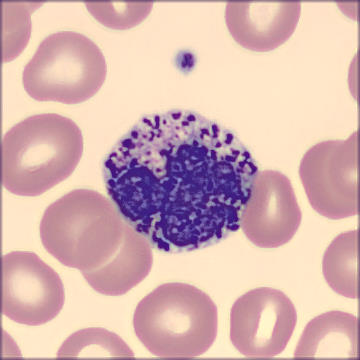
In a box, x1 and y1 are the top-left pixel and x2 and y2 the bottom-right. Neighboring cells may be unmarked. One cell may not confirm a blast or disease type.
Peripheral blood smear.
Basophil: x1=102 y1=107 x2=259 y2=254